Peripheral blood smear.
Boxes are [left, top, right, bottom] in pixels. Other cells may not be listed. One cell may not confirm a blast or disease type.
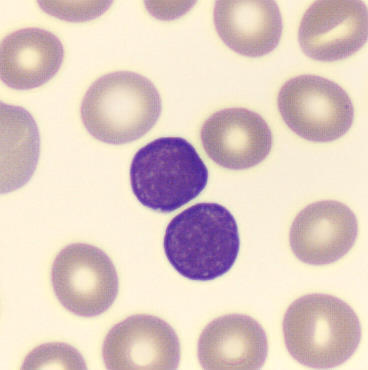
[127, 134, 210, 213]: follicular lymphoma cell
[161, 200, 243, 281]: follicular lymphoma cell